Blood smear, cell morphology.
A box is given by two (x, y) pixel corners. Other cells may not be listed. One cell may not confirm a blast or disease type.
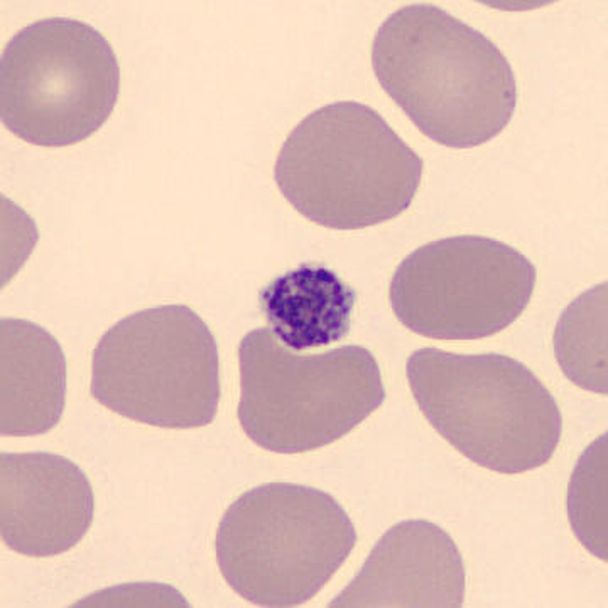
(245, 244)-(381, 368): giant platelet